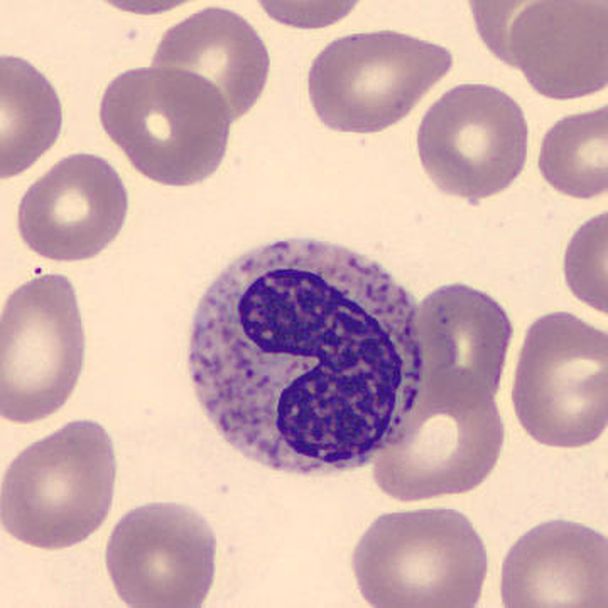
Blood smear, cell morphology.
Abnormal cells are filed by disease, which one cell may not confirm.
This is a metamyelocyte.